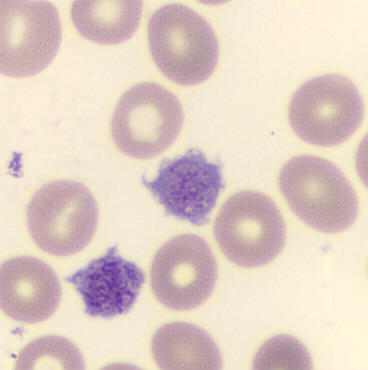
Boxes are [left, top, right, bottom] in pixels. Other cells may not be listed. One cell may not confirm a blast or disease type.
Microscope photo of a blood film.
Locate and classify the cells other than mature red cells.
Giant platelet: [65, 249, 145, 319]
Giant platelet: [142, 147, 225, 225]